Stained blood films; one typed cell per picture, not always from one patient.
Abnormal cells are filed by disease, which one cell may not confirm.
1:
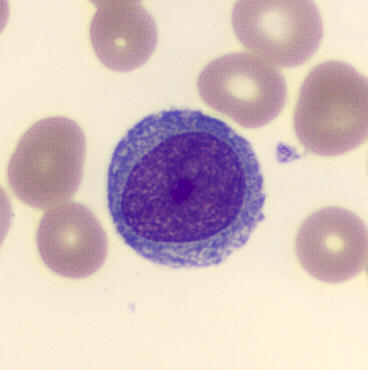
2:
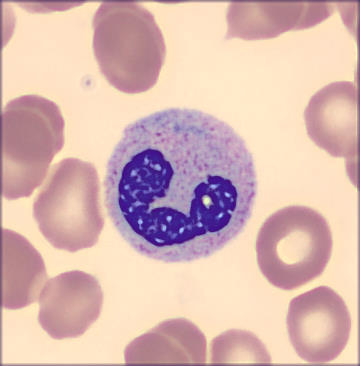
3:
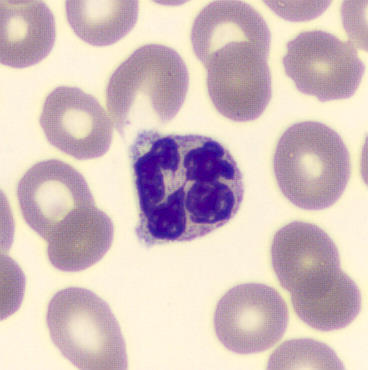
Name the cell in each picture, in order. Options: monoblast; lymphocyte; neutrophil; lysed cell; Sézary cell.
1: monoblast
2: neutrophil
3: neutrophil